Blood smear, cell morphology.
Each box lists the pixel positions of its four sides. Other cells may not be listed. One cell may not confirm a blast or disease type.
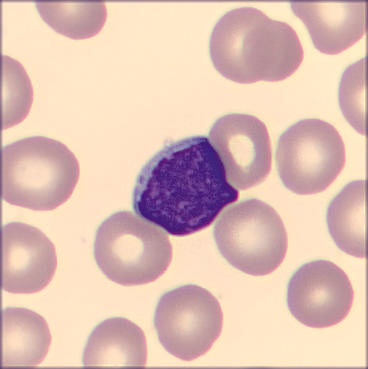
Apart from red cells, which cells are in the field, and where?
Chronic lymphocytic leukemia cell: left=130, top=134, right=237, bottom=238